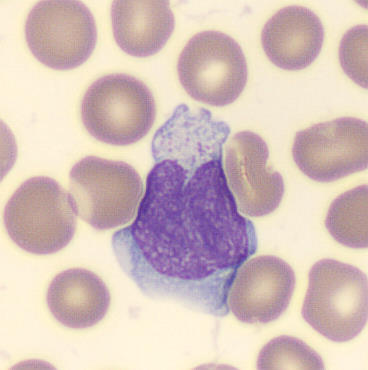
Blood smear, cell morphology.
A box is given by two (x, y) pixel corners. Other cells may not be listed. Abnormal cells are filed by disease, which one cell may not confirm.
(110, 100)-(260, 319): hyperbasophilic/activated lymphocyte